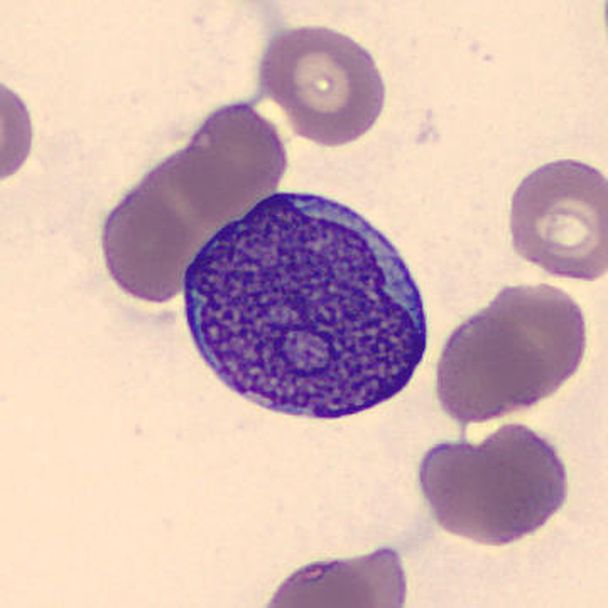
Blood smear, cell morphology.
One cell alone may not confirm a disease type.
Classified as a myeloblast.